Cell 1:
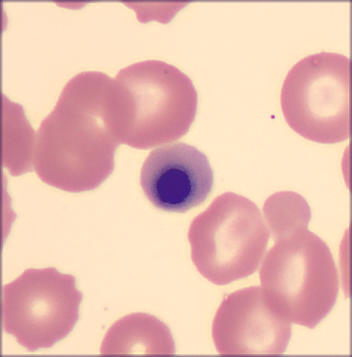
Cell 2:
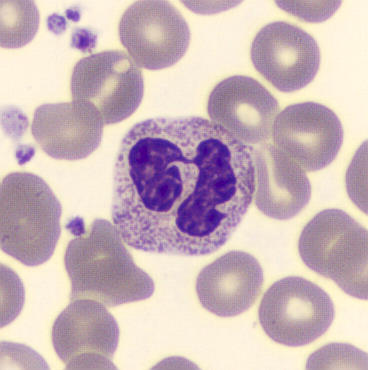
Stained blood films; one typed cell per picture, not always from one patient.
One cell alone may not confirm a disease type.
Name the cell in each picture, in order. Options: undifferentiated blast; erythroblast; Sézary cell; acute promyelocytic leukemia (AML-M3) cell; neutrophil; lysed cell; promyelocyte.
Cell 1: erythroblast
Cell 2: neutrophil